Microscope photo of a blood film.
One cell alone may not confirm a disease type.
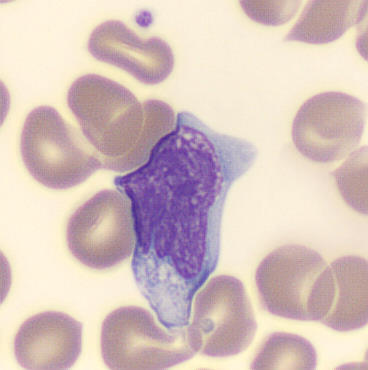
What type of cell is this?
Hyperbasophilic/activated lymphocyte.